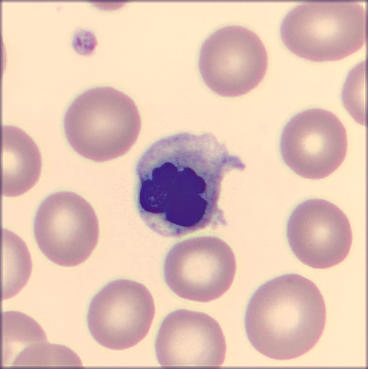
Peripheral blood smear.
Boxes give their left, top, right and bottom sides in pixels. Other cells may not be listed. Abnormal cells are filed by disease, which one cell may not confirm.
Erythroblast: left=133, top=130, right=226, bottom=238